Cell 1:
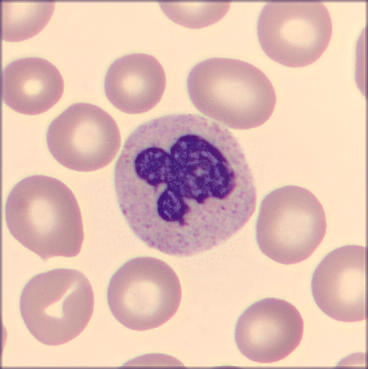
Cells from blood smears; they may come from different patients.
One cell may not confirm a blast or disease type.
Neutrophil.
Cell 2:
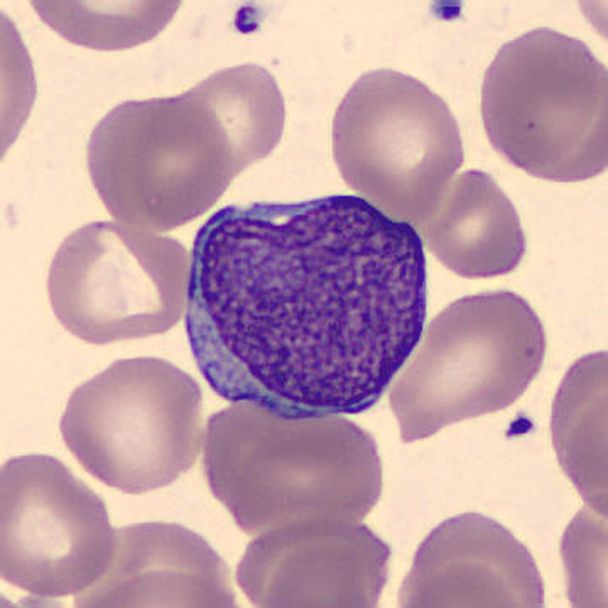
Myeloblast.
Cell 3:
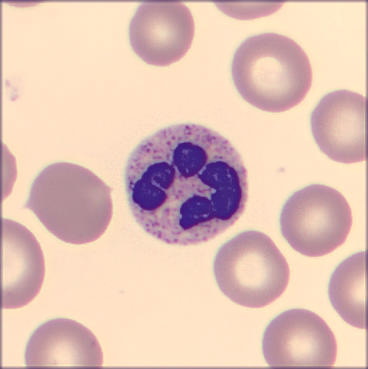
Neutrophil.
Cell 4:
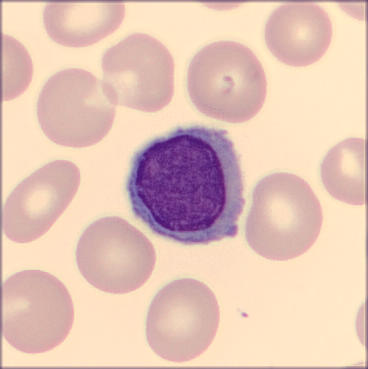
Lymphocyte.